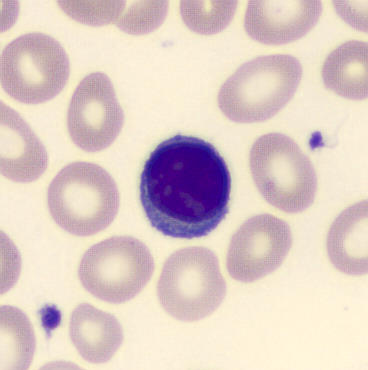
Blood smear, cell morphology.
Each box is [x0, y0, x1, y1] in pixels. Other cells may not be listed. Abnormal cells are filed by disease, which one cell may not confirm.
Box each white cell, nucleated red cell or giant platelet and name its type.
Lymphocyte: [136, 130, 234, 241]